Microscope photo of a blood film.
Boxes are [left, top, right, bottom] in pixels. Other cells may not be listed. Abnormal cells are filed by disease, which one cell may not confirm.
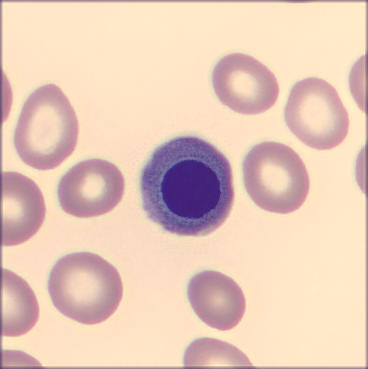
Erythroblast: [138, 134, 234, 238]